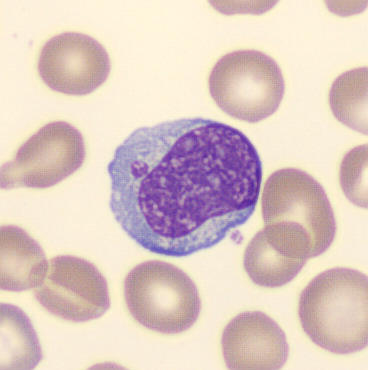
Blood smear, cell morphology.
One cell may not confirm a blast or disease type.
The cell is a hyperbasophilic/activated lymphocyte.